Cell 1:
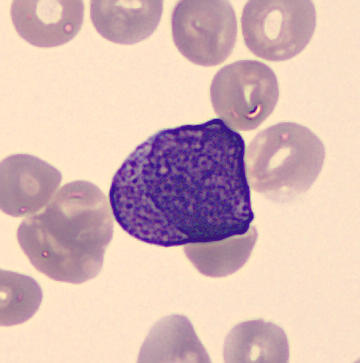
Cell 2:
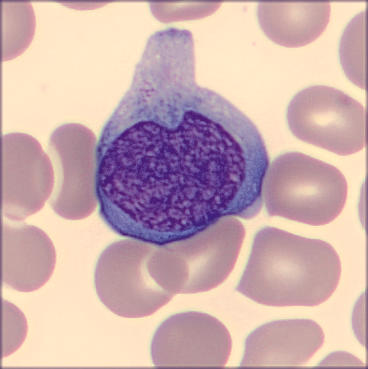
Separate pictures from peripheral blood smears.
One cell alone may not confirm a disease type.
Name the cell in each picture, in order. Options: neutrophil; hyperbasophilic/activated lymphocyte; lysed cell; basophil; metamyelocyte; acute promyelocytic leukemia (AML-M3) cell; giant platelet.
Cell 1: acute promyelocytic leukemia (AML-M3) cell
Cell 2: hyperbasophilic/activated lymphocyte